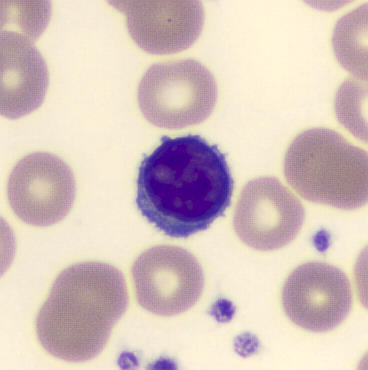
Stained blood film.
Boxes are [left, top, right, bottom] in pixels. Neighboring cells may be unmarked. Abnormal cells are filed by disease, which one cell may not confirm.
Lymphocyte: [132, 131, 235, 239]